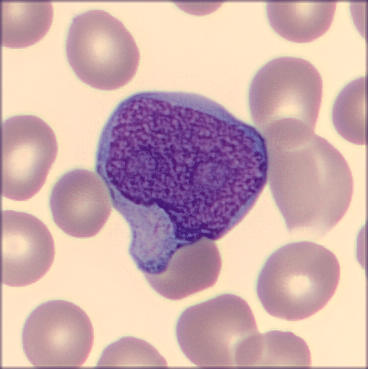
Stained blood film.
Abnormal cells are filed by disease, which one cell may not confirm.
Cell type: myeloblast.